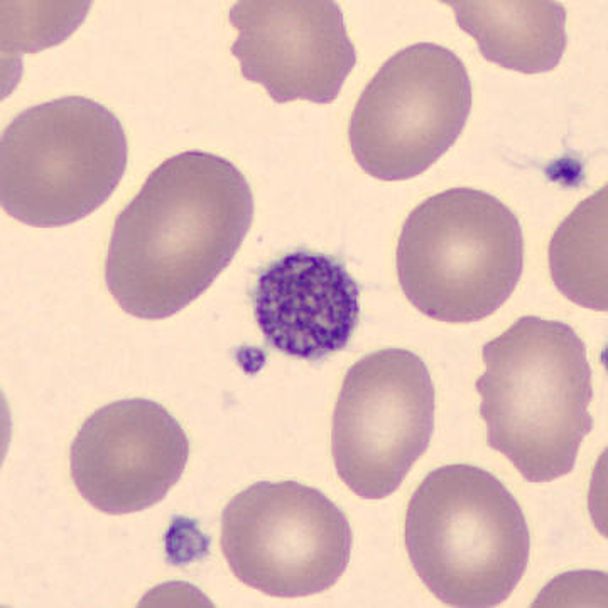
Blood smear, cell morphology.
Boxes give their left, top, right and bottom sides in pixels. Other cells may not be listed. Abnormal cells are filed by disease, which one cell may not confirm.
left=258, top=220, right=394, bottom=388: giant platelet